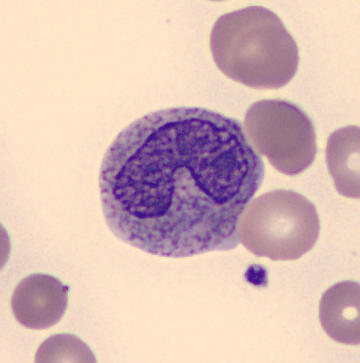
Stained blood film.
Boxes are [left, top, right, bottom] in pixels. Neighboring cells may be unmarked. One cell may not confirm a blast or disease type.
Metamyelocyte: [97, 102, 262, 258]